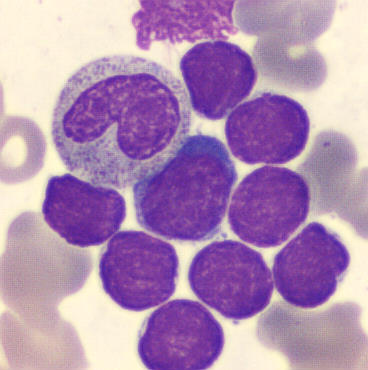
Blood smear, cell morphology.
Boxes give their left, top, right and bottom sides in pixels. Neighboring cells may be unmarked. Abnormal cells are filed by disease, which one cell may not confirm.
Follicular lymphoma cell: left=40, top=173, right=126, bottom=246
Metamyelocyte: left=57, top=51, right=173, bottom=179
Follicular lymphoma cell: left=82, top=235, right=181, bottom=312
Follicular lymphoma cell: left=134, top=134, right=237, bottom=242
Follicular lymphoma cell: left=178, top=41, right=258, bottom=119
Follicular lymphoma cell: left=193, top=235, right=275, bottom=317
Follicular lymphoma cell: left=229, top=70, right=316, bottom=162
Follicular lymphoma cell: left=278, top=216, right=355, bottom=310
8 cells are marked: follicular lymphoma cell (7) and metamyelocyte (1).